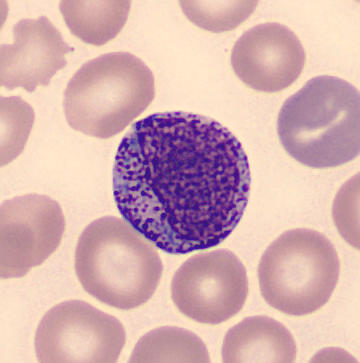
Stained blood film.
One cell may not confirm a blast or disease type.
This is a promyelocyte.